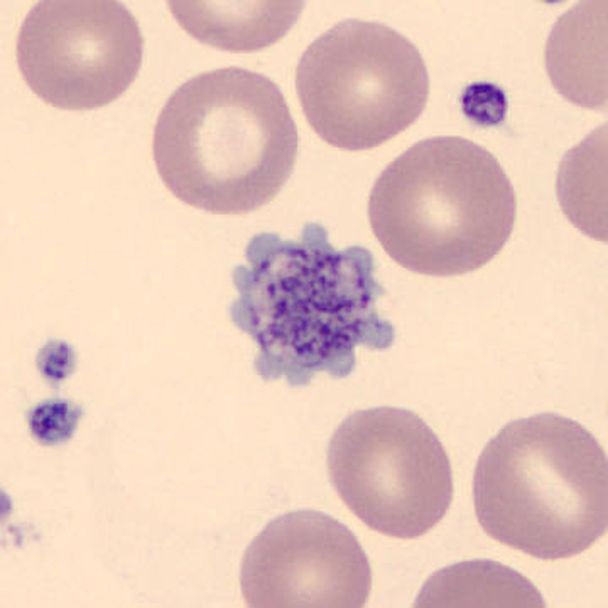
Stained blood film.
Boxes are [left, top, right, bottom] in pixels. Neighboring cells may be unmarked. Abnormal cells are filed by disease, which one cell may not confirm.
Giant platelet: [227, 222, 396, 390]